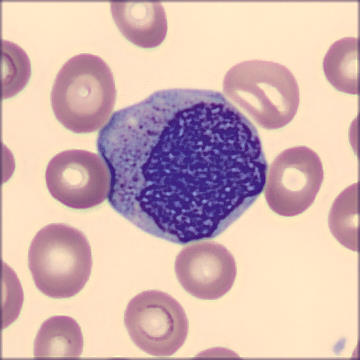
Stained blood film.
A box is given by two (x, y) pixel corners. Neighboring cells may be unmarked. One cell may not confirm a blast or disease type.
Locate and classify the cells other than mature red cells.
Acute promyelocytic leukemia (AML-M3) cell: (93, 85)-(269, 246)